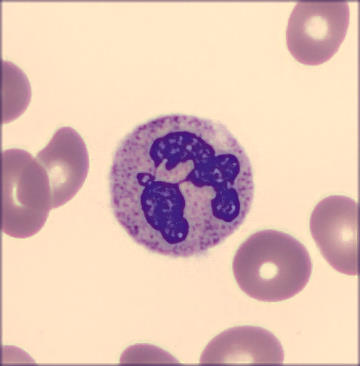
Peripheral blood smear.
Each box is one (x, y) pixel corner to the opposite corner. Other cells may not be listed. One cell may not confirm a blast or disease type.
Neutrophil: (107, 111) to (255, 260)